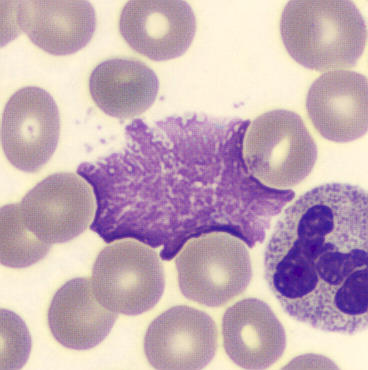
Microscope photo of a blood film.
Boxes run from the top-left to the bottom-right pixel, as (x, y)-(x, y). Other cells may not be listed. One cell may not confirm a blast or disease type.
(77, 109)-(295, 262): lysed cell